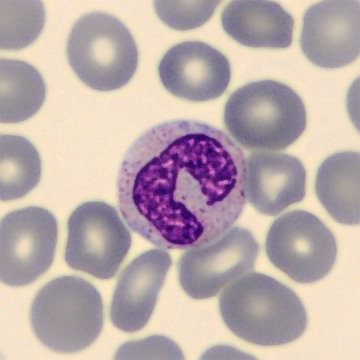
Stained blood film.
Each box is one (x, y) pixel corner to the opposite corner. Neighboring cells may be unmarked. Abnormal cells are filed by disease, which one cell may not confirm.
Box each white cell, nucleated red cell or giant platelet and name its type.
Neutrophil: (114, 116) to (251, 253)